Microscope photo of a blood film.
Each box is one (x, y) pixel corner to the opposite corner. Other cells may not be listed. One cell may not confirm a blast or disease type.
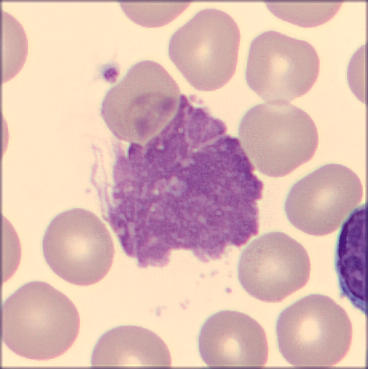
Lysed cell: (102, 95) to (263, 268)